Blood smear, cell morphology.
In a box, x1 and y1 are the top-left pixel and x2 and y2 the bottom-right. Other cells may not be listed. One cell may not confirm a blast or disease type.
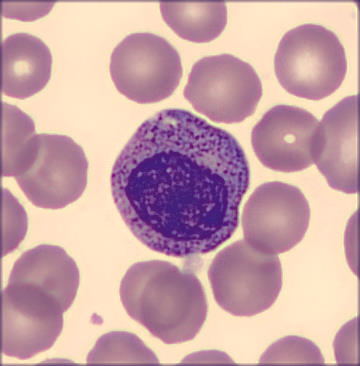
Myelocyte: x1=109 y1=106 x2=249 y2=258